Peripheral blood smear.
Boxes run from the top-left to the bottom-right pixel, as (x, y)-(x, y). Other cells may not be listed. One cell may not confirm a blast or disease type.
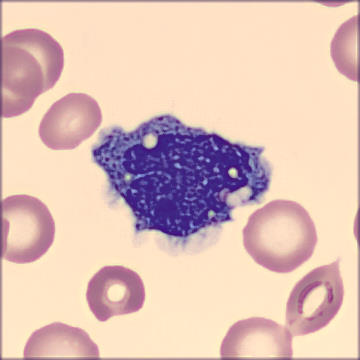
(89, 111)-(272, 258): monocyte